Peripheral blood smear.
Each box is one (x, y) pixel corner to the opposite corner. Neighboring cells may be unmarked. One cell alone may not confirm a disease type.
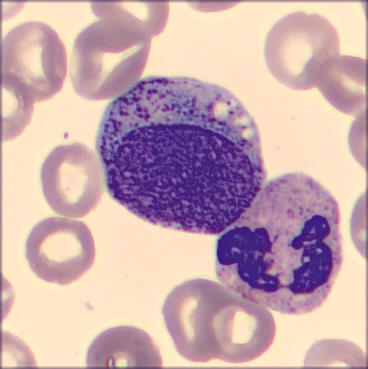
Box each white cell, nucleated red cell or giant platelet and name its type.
Promyelocyte: (92, 72) to (265, 235)
Neutrophil: (224, 167) to (331, 309)